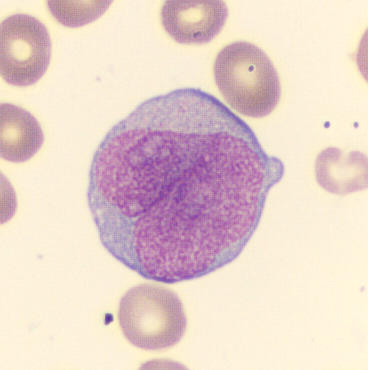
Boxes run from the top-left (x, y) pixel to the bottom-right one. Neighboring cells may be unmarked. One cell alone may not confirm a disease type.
Peripheral blood smear.
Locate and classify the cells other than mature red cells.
Acute promyelocytic leukemia (AML-M3) cell: (86, 85) to (276, 286)